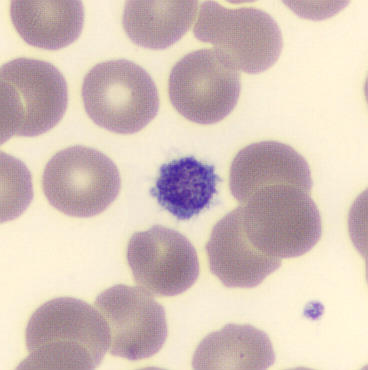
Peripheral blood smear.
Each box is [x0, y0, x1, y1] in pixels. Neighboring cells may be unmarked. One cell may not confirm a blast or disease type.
Giant platelet: [151, 154, 220, 221]